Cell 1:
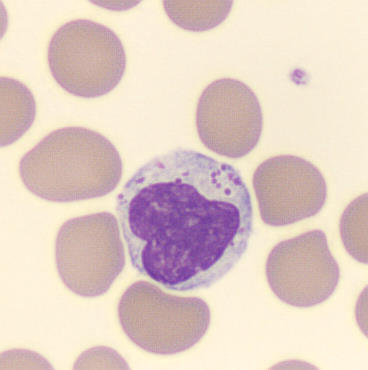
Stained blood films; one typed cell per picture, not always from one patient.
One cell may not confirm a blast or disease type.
Large granular lymphocyte.
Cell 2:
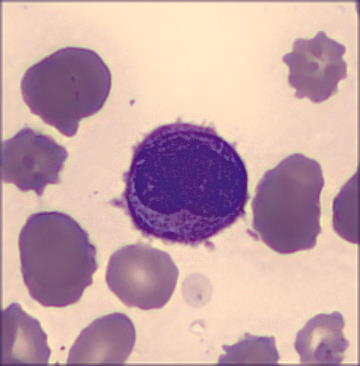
Acute promyelocytic leukemia (AML-M3) cell.
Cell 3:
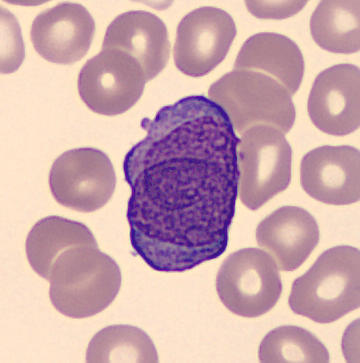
Acute promyelocytic leukemia (AML-M3) cell.
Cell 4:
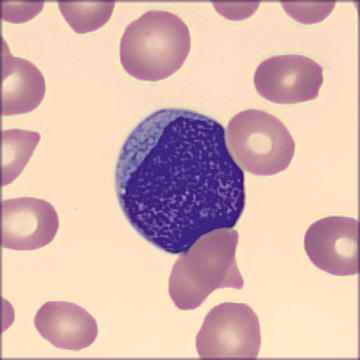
Undifferentiated blast.
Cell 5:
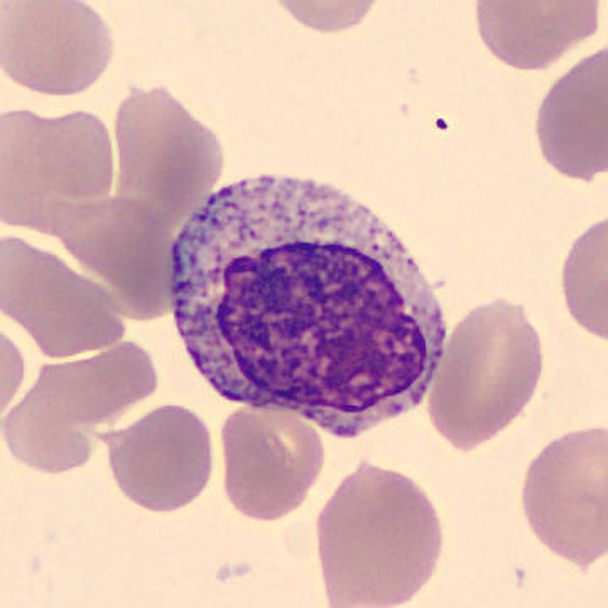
Myelocyte.
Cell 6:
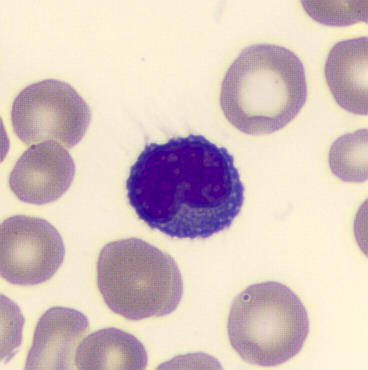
Lymphocyte.
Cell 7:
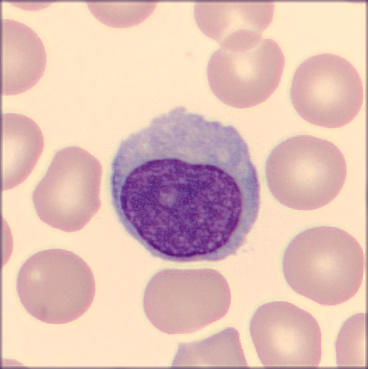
Hyperbasophilic/activated lymphocyte.
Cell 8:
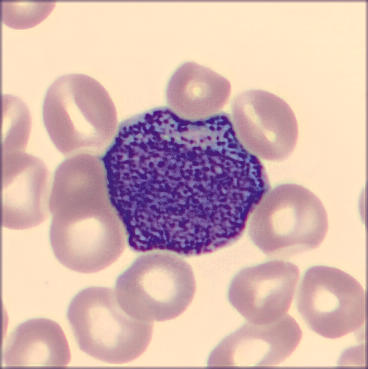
Promyelocyte.